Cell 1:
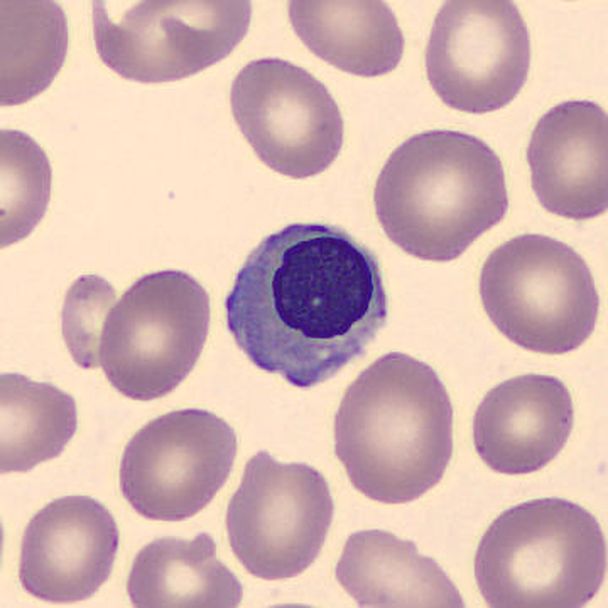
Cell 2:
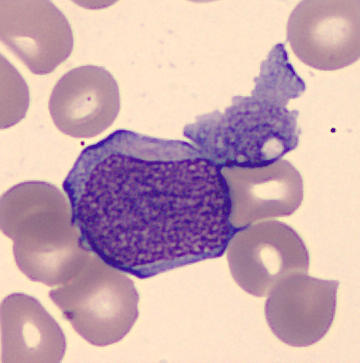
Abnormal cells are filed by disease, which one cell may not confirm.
Stained blood films; one typed cell per picture, not always from one patient.
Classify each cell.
Cell 1: erythroblast
Cell 2: myeloblast